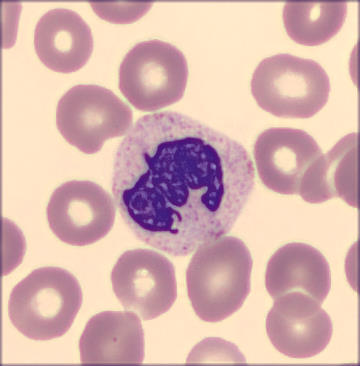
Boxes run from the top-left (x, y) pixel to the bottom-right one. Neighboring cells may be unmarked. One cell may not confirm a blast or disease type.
Peripheral blood smear.
(110, 109) to (253, 259): neutrophil